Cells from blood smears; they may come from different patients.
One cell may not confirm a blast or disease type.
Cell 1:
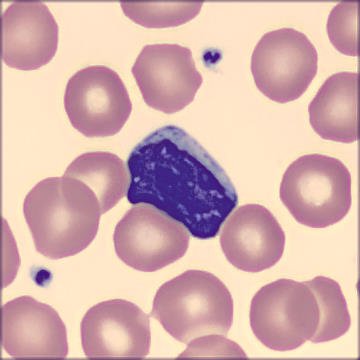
Chronic lymphocytic leukemia cell.
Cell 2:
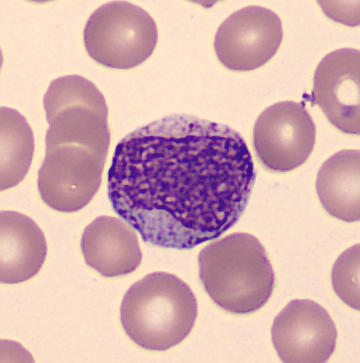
Myelocyte.